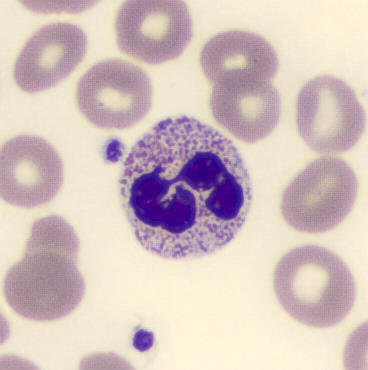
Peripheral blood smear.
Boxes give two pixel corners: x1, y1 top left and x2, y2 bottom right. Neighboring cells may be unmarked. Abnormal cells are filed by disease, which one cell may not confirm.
x1=118 y1=113 x2=256 y2=263: neutrophil